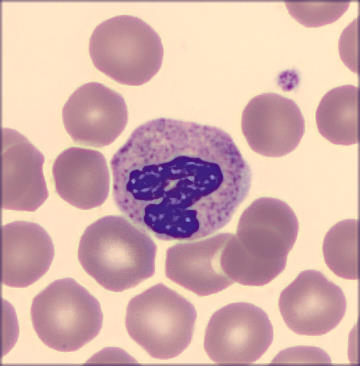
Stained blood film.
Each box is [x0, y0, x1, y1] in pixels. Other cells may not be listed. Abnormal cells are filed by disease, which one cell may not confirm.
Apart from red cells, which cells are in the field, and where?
Neutrophil: [109, 115, 250, 242]